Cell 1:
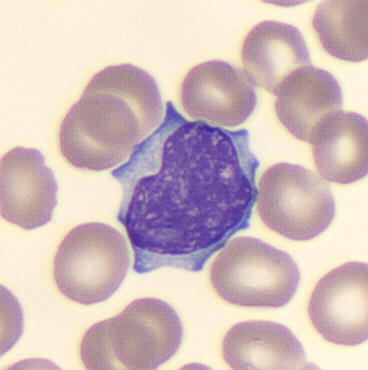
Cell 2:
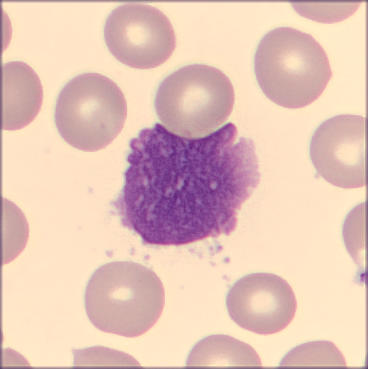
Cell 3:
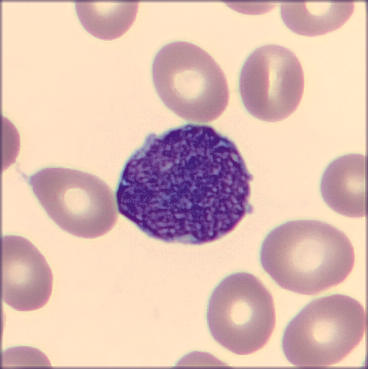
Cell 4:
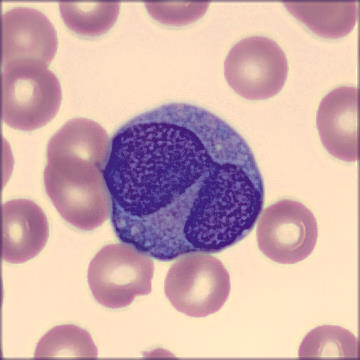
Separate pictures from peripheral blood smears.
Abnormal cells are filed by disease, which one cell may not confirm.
Cell 1: hyperbasophilic/activated lymphocyte
Cell 2: lysed cell
Cell 3: lymphoblast
Cell 4: acute promyelocytic leukemia (AML-M3) cell